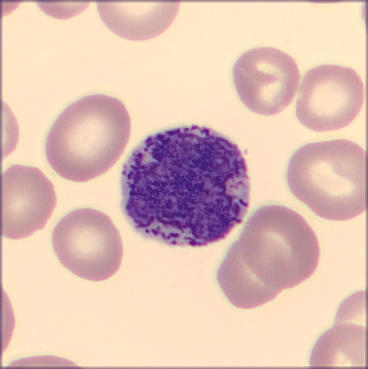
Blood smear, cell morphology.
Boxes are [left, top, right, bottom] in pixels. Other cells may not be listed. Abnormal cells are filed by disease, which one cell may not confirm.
[118, 122, 253, 249]: basophil